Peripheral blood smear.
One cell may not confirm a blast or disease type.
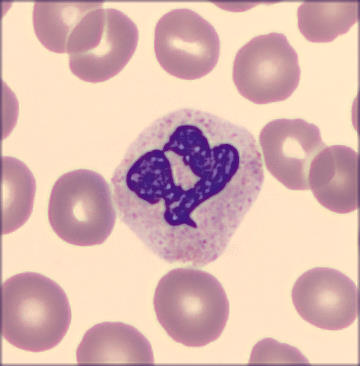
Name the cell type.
Neutrophil.